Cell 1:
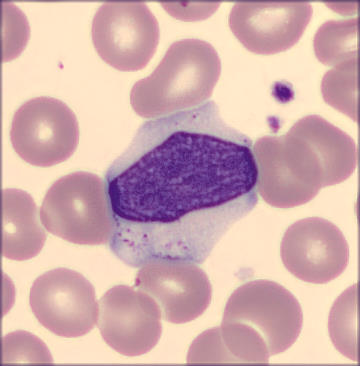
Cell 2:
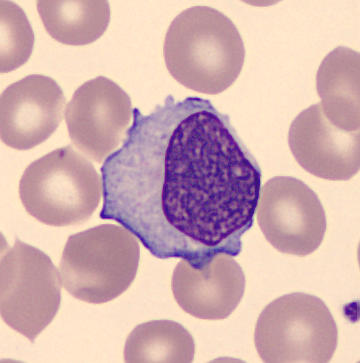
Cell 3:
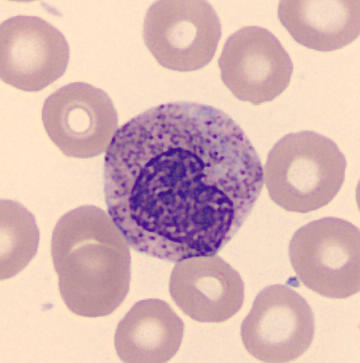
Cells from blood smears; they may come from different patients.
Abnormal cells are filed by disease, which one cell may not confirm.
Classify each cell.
Cell 1: large granular lymphocyte
Cell 2: hyperbasophilic/activated lymphocyte
Cell 3: metamyelocyte